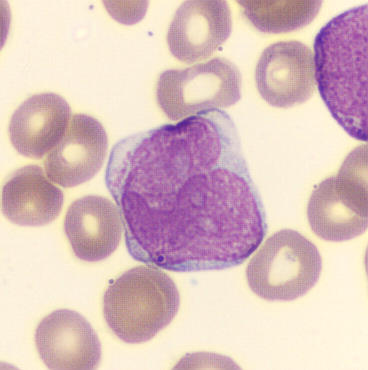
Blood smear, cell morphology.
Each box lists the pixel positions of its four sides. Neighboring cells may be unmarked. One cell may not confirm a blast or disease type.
Acute promyelocytic leukemia (AML-M3) cell: left=104, top=108, right=271, bottom=275